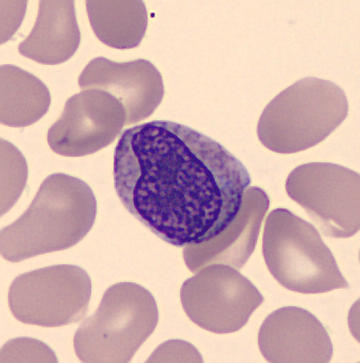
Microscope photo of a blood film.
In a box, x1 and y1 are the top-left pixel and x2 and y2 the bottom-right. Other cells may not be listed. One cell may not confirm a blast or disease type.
Myelocyte: x1=112 y1=117 x2=259 y2=268